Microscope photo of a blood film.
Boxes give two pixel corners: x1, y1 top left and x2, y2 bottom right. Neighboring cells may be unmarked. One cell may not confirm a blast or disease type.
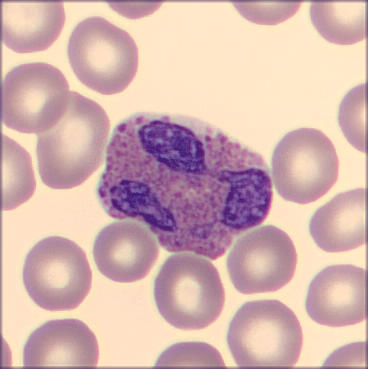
x1=96 y1=107 x2=269 y2=259: eosinophil